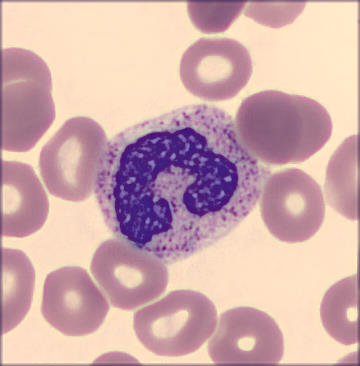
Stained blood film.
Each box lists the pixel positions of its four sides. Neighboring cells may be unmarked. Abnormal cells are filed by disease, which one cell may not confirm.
left=94, top=104, right=259, bottom=264: neutrophil